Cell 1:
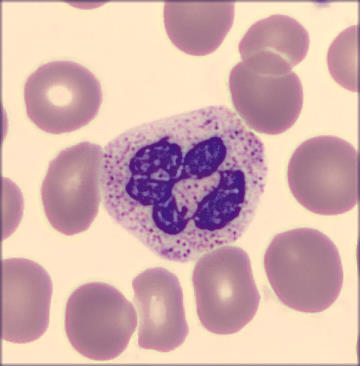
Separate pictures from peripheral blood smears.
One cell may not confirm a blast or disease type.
Neutrophil.
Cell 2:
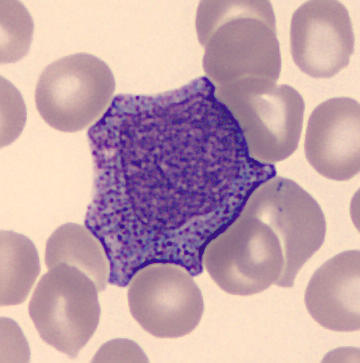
Promyelocyte.
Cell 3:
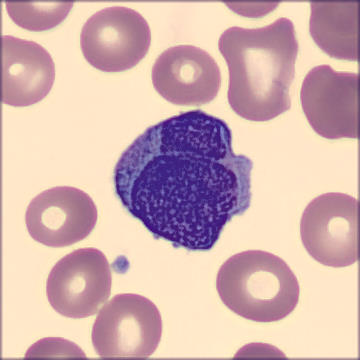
Acute promyelocytic leukemia (AML-M3) cell.